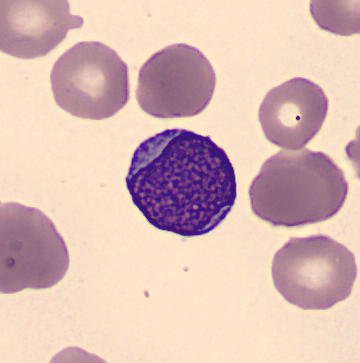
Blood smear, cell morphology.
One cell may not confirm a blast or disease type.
Monoblast.